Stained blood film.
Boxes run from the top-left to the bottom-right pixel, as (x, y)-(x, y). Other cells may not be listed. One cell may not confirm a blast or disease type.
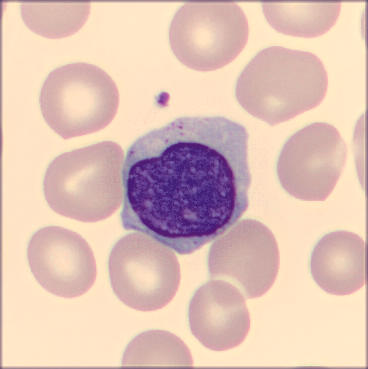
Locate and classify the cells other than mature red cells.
Large granular lymphocyte: (121, 115)-(252, 257)